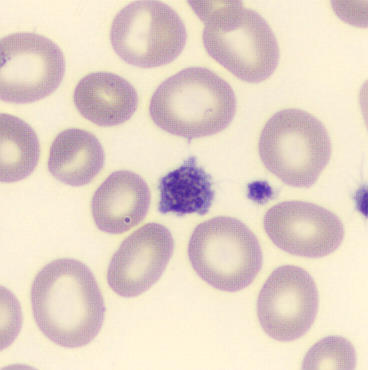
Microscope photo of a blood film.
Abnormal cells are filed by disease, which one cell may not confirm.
Cell type: giant platelet.